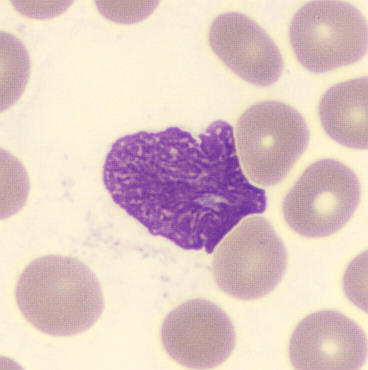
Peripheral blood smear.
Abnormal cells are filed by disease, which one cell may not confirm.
Lysed cell.